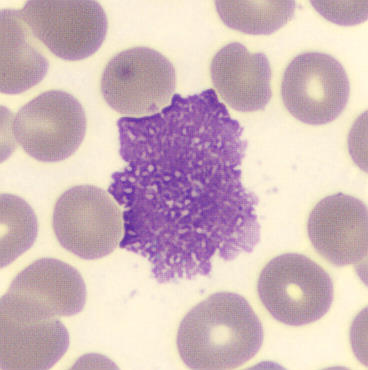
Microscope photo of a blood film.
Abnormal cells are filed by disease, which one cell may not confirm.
The cell is a lysed cell.